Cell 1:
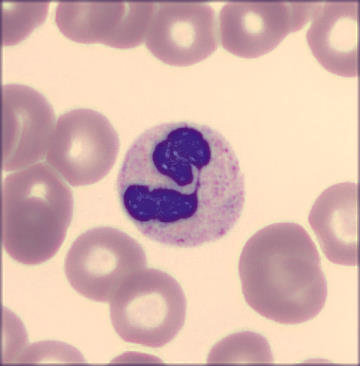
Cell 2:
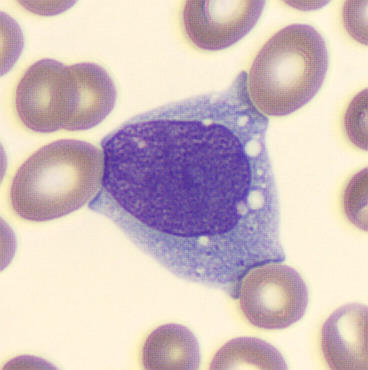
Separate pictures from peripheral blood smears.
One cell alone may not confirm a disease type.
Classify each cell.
Cell 1: neutrophil
Cell 2: monoblast